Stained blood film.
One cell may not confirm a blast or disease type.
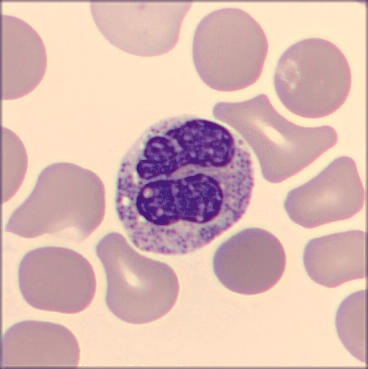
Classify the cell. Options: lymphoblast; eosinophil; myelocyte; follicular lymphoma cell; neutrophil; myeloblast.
This is a neutrophil.